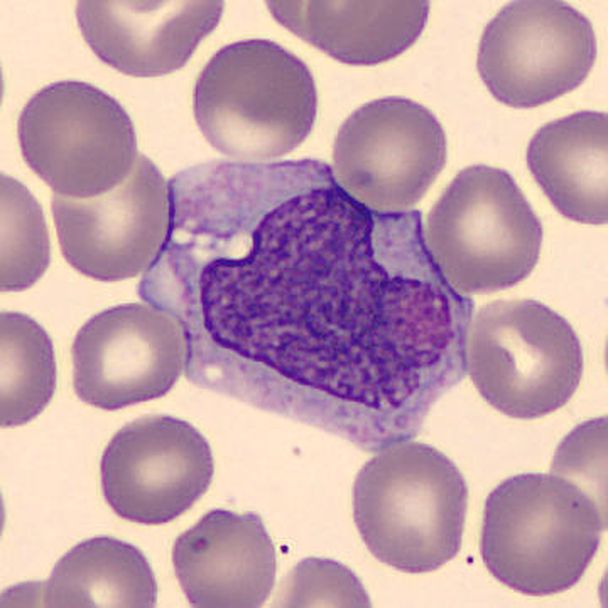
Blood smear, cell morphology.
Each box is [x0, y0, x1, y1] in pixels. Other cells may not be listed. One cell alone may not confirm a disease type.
Monocyte: [134, 153, 478, 456]